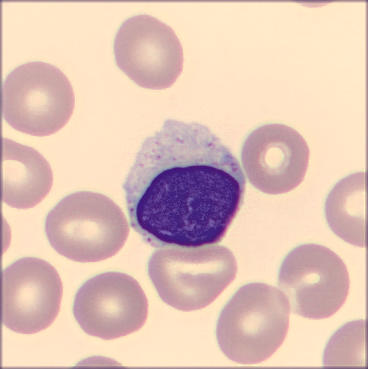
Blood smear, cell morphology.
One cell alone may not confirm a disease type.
Cell type: large granular lymphocyte.